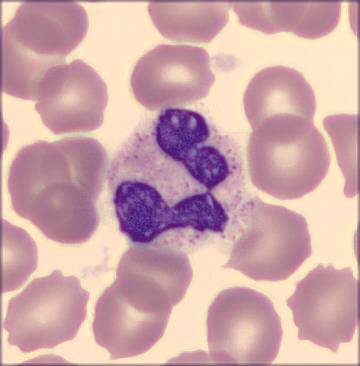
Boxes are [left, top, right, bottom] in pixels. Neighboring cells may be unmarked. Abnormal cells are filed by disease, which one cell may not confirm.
Microscope photo of a blood film.
Neutrophil: [107, 104, 244, 255]